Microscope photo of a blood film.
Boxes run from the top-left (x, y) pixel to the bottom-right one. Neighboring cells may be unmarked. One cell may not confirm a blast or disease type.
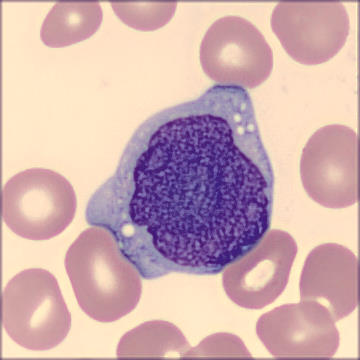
Monoblast: (89, 84) to (274, 280)